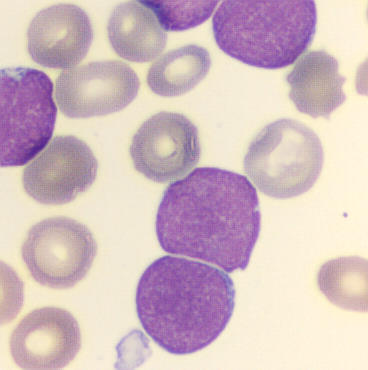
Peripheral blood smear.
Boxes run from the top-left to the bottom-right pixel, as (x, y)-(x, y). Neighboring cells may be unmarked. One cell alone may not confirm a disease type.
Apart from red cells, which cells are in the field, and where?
Lymphoblast: (2, 58)-(84, 169)
Lymphoblast: (110, 267)-(221, 351)
Lymphoblast: (153, 163)-(262, 274)
Lymphoblast: (216, 0)-(291, 85)
4 cells are marked: lymphoblast (4).